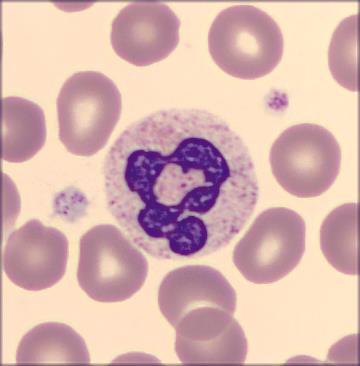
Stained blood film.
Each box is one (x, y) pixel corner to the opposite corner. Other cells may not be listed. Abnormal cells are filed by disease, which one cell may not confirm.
(103, 105) to (258, 258): neutrophil